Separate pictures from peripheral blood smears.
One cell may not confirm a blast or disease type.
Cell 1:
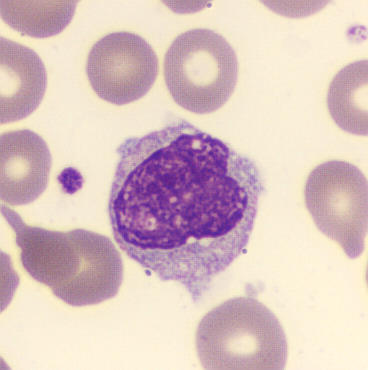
Monocyte.
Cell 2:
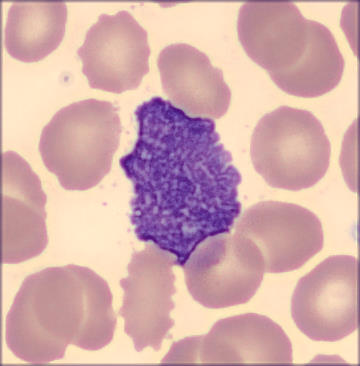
Lysed cell.